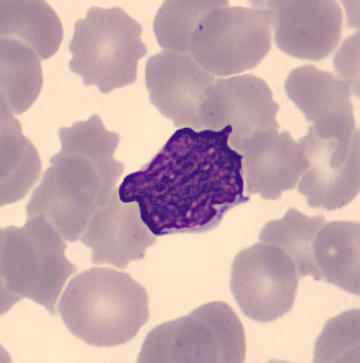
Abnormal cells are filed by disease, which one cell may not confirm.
Peripheral blood smear.
Follicular lymphoma cell.